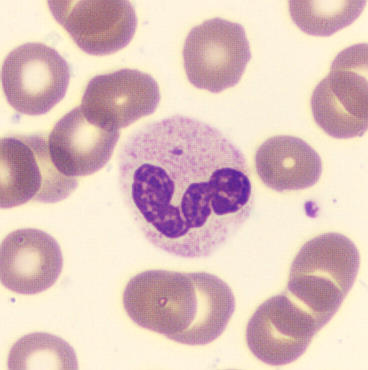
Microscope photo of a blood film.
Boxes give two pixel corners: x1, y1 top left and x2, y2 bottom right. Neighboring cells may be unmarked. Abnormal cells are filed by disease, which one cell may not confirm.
Neutrophil: x1=116 y1=113 x2=257 y2=264